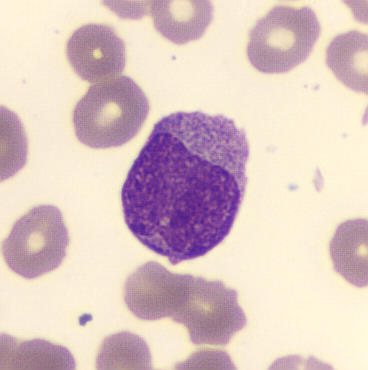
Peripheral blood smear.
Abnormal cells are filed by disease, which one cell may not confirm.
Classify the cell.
Acute promyelocytic leukemia (AML-M3) cell.